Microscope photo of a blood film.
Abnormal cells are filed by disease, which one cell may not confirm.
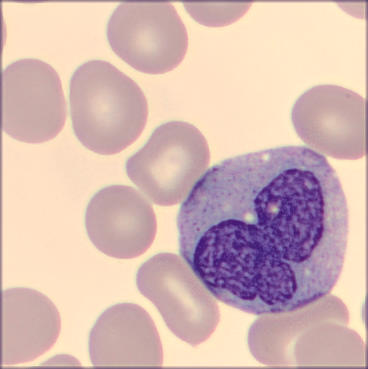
The cell is a monocyte.